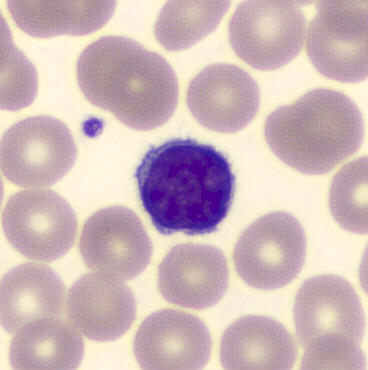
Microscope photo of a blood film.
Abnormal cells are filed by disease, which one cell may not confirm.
The cell is a lymphocyte.